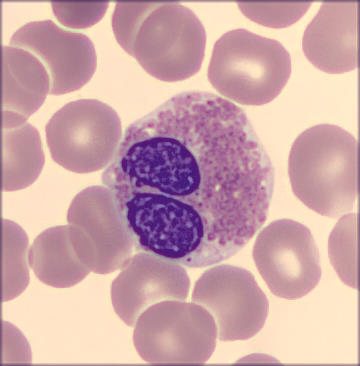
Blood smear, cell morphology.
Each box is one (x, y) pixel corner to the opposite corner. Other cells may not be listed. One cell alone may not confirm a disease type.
(105, 88) to (277, 269): eosinophil